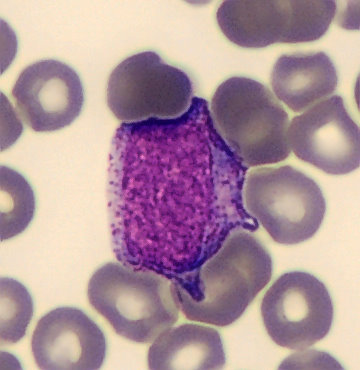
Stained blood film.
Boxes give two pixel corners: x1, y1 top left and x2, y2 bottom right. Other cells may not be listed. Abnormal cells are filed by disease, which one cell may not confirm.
x1=100 y1=101 x2=252 y2=278: promyelocyte